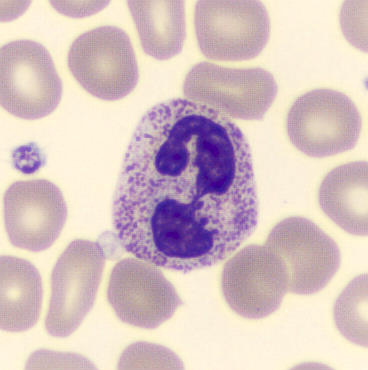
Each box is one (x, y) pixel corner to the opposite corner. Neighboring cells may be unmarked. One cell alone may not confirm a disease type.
Peripheral blood smear.
(108, 96) to (262, 275): neutrophil